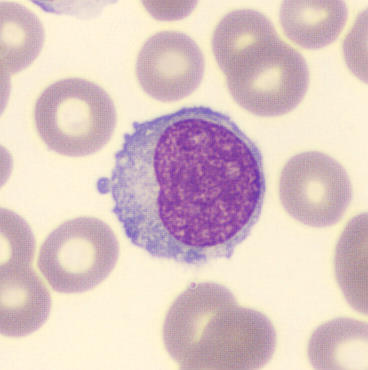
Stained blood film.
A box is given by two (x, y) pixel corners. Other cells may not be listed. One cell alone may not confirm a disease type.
Hyperbasophilic/activated lymphocyte: (108, 104)-(269, 268)